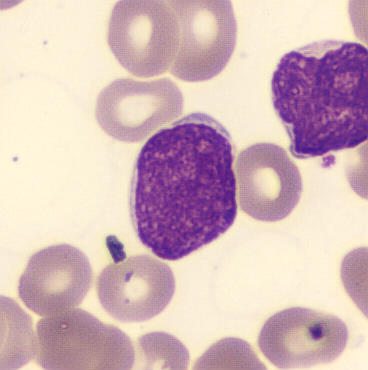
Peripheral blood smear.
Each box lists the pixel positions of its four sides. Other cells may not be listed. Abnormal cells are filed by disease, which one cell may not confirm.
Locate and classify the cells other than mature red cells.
Myeloblast or undifferentiated blast (labeled differently on repeated readings): left=127, top=111, right=239, bottom=260
Myeloblast or undifferentiated blast (labeled differently on repeated readings): left=258, top=50, right=357, bottom=173